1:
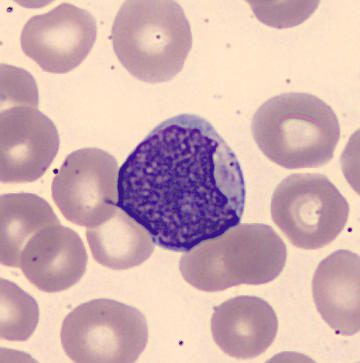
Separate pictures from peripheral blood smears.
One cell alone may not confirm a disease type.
Myeloblast.
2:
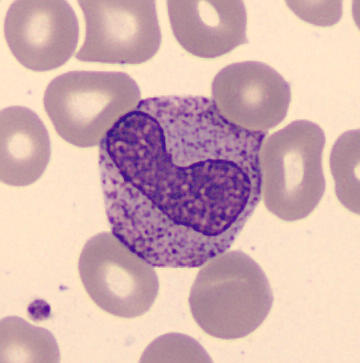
Metamyelocyte.
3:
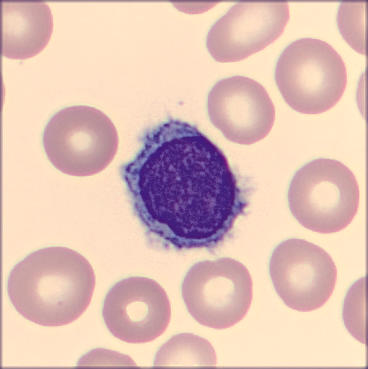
Marginal zone lymphoma cell.
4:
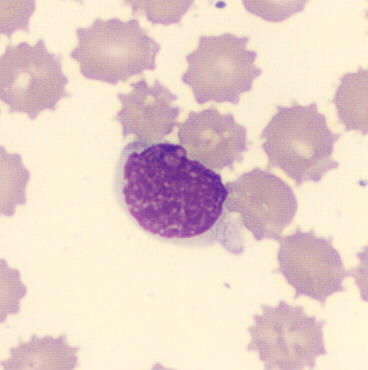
Undifferentiated blast.
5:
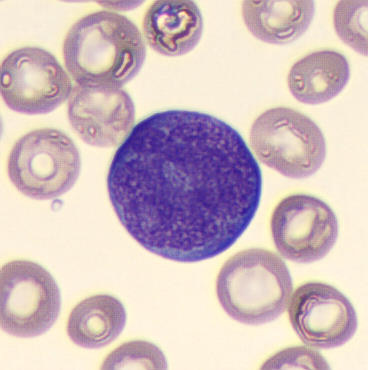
Acute promyelocytic leukemia (AML-M3) cell.
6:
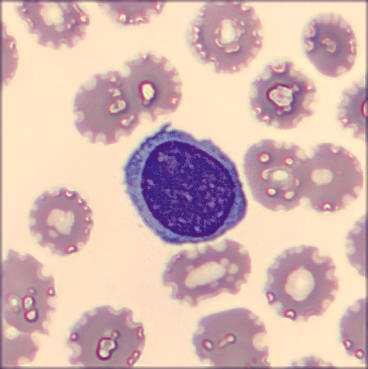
Lymphocyte.